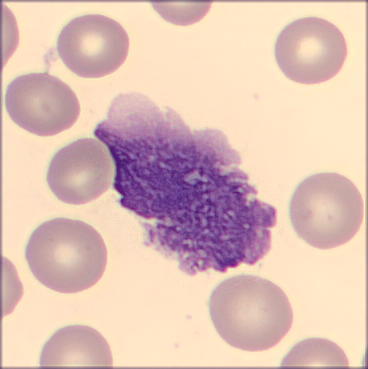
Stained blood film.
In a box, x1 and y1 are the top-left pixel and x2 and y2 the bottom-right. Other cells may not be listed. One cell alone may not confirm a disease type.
Lysed cell: x1=97 y1=105 x2=276 y2=278